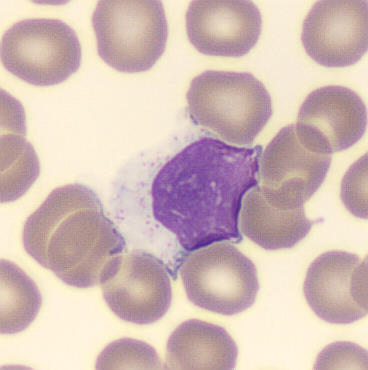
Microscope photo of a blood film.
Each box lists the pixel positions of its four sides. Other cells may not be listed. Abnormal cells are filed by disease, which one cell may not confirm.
Large granular lymphocyte: left=144, top=128, right=259, bottom=268